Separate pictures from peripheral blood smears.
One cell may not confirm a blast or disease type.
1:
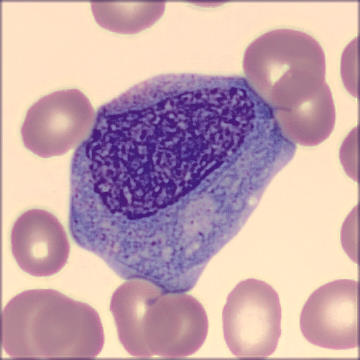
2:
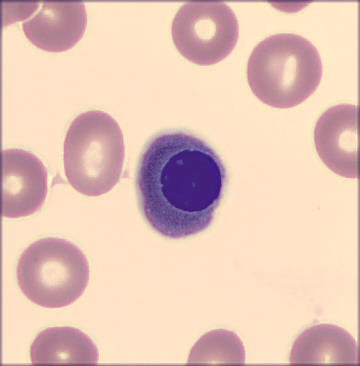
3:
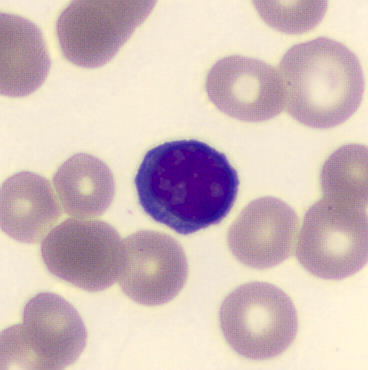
1: promyelocyte
2: erythroblast
3: lymphocyte